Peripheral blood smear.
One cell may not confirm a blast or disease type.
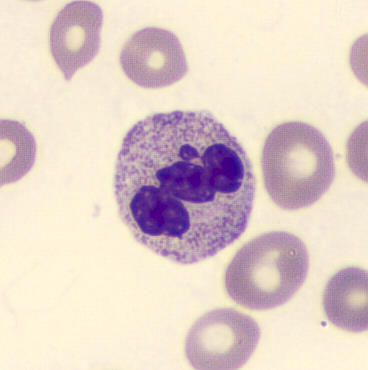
Cell type: neutrophil.